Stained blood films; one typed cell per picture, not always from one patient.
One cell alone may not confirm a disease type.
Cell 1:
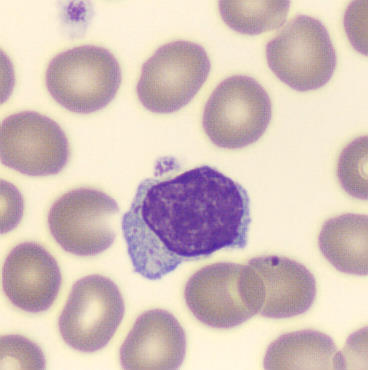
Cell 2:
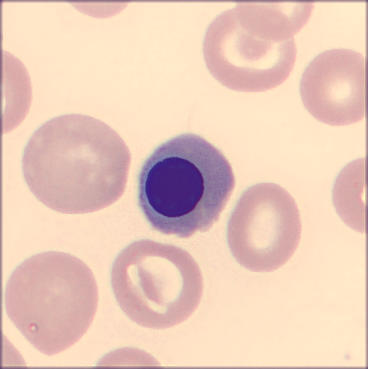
Cell 1: large granular lymphocyte
Cell 2: erythroblast